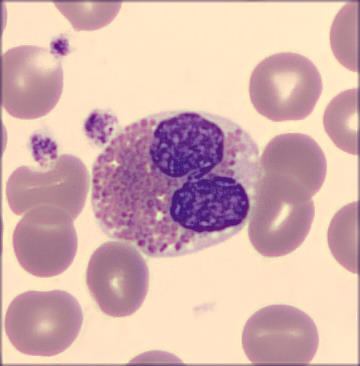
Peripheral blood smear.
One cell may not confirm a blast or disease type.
This is an eosinophil.